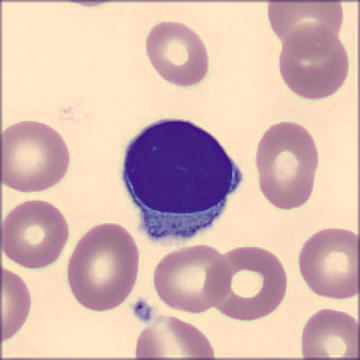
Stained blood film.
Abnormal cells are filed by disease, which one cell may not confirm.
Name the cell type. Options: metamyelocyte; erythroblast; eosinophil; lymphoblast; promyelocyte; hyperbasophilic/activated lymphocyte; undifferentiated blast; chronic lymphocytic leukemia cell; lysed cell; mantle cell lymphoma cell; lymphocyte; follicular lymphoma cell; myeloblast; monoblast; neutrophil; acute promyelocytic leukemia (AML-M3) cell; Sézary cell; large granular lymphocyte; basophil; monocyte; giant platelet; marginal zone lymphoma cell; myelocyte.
The cell is a Sézary cell.